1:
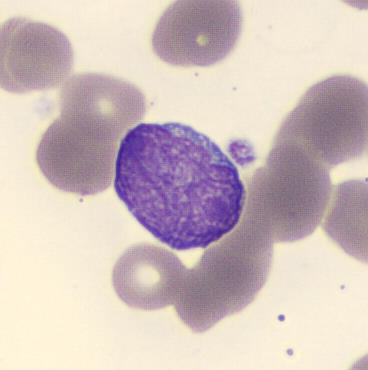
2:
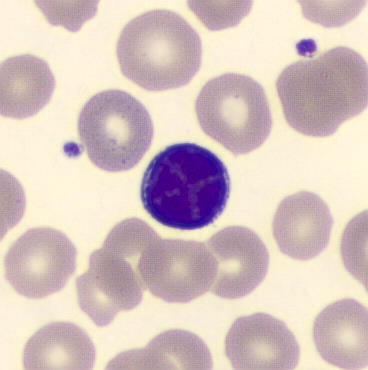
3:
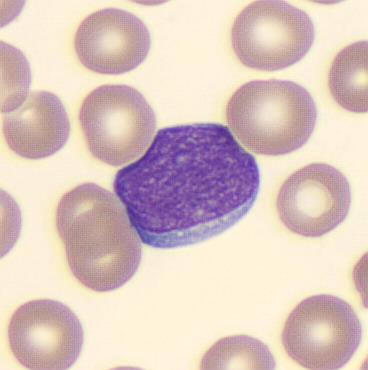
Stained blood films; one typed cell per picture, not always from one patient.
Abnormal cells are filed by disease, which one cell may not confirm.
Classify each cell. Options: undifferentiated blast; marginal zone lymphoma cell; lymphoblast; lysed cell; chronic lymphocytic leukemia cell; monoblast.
1: undifferentiated blast
2: chronic lymphocytic leukemia cell
3: lymphoblast